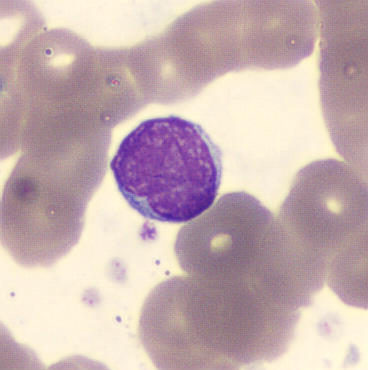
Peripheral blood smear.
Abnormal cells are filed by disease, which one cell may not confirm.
Sézary cell.